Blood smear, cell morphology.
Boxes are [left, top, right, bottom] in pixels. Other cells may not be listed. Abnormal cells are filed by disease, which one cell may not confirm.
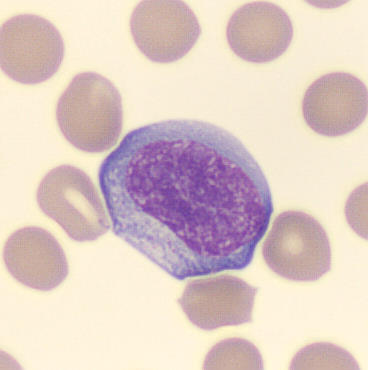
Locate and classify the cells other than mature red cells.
Hyperbasophilic/activated lymphocyte: [96, 115, 274, 285]